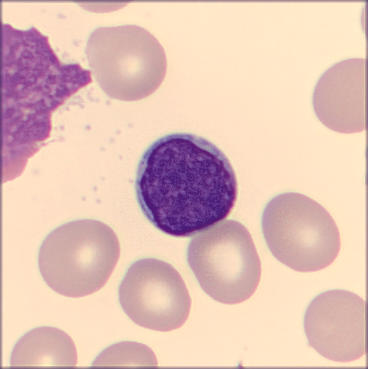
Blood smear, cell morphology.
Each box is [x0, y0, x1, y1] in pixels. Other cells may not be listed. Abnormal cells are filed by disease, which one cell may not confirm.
[0, 29, 69, 169]: lysed cell
[133, 130, 238, 238]: chronic lymphocytic leukemia cell